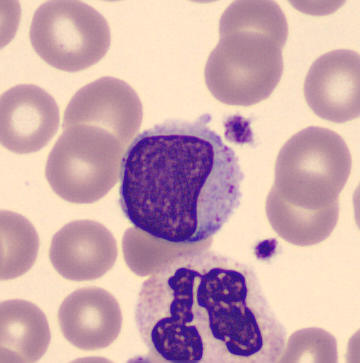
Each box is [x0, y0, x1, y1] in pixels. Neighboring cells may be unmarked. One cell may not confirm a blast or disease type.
Peripheral blood smear.
[117, 116, 242, 272]: large granular lymphocyte